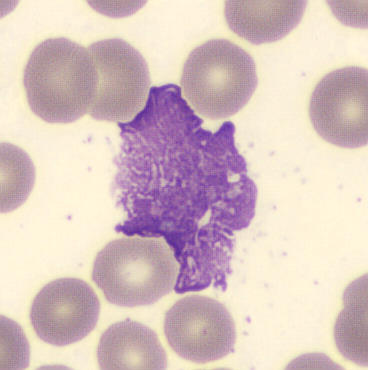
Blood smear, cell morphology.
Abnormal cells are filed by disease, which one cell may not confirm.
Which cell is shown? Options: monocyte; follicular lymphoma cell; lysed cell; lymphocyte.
The cell is a lysed cell.